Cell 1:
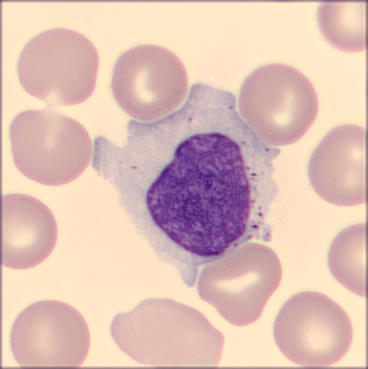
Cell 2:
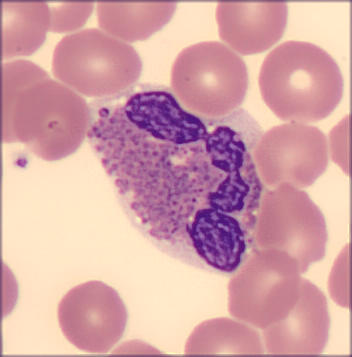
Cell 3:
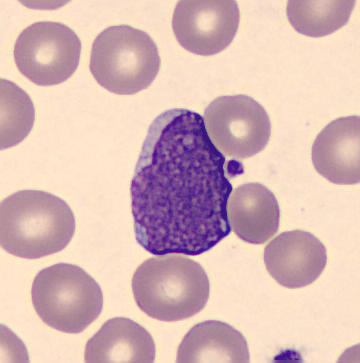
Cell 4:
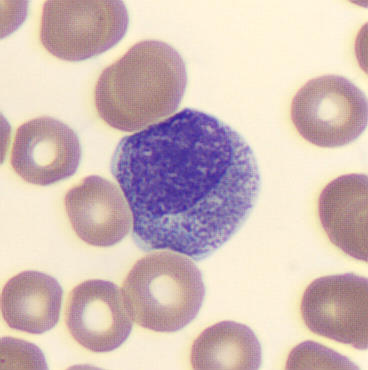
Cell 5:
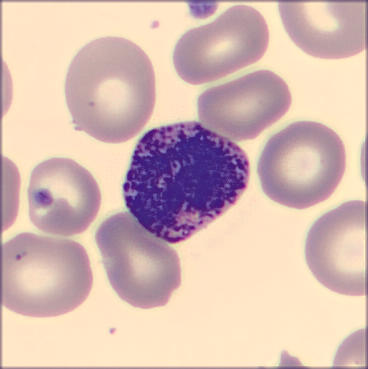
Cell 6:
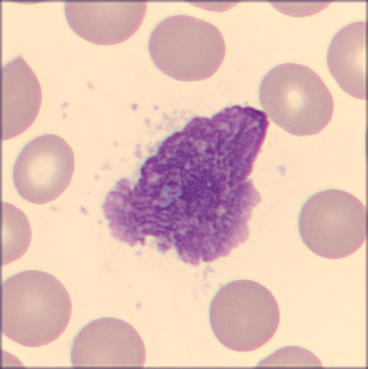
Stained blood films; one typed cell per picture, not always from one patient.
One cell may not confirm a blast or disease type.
Cell 1: large granular lymphocyte
Cell 2: eosinophil
Cell 3: lymphoblast
Cell 4: myelocyte
Cell 5: basophil
Cell 6: lysed cell